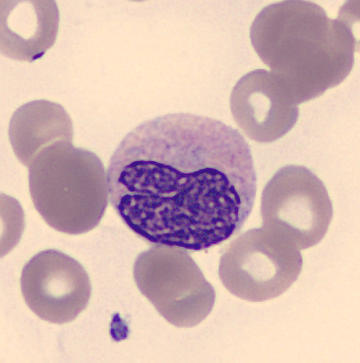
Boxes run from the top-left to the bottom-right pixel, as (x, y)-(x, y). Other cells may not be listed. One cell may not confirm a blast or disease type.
Stained blood film.
Metamyelocyte: (105, 112)-(257, 255)